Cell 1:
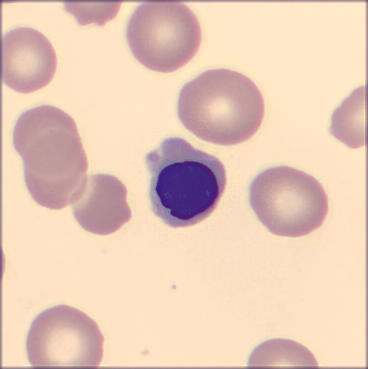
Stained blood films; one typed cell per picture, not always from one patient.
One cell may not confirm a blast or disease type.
Erythroblast.
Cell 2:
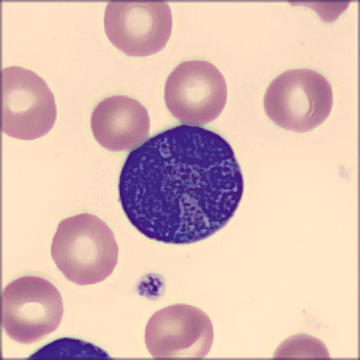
Acute promyelocytic leukemia (AML-M3) cell.
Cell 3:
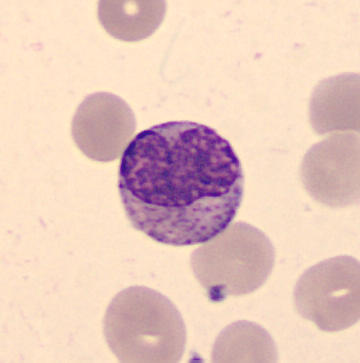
Metamyelocyte.
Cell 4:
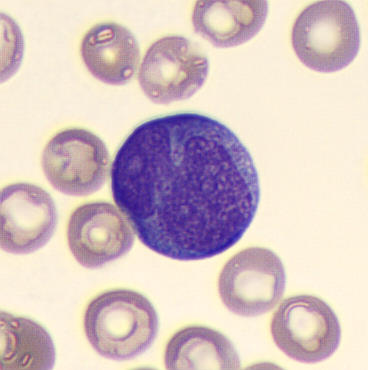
Acute promyelocytic leukemia (AML-M3) cell.
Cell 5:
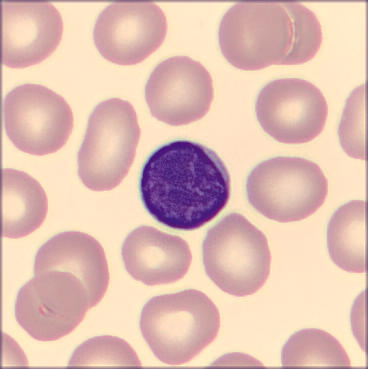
Lymphocyte.
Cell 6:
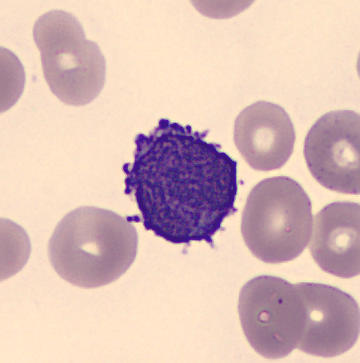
Acute promyelocytic leukemia (AML-M3) cell.